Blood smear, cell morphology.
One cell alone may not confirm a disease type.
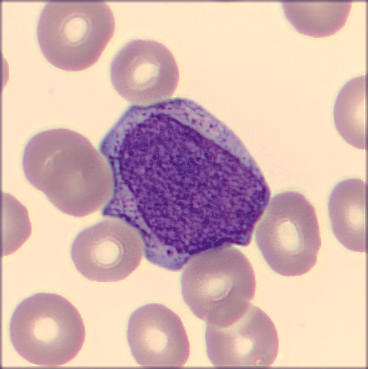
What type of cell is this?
The cell is a myeloblast.